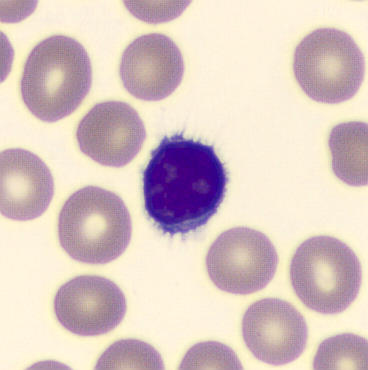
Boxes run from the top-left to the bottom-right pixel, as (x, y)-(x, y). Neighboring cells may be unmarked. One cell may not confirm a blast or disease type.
Peripheral blood smear.
Lymphocyte: (140, 131)-(230, 238)